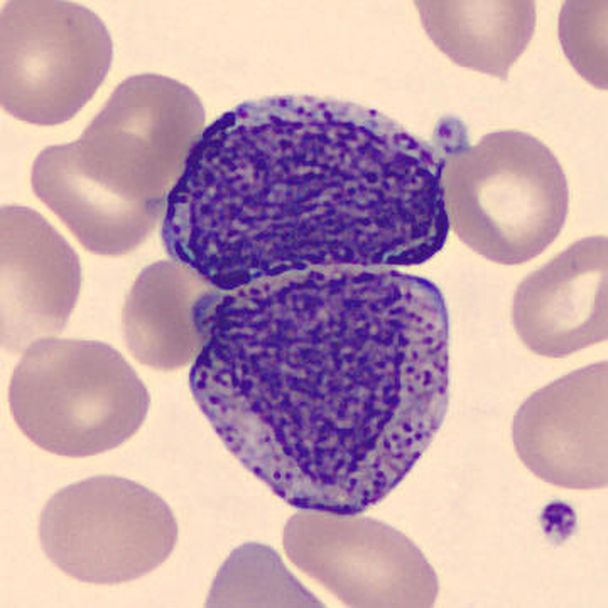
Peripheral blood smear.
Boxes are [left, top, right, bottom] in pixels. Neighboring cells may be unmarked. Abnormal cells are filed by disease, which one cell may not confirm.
Myelocyte: [151, 90, 463, 254]
Myelocyte: [179, 253, 523, 521]